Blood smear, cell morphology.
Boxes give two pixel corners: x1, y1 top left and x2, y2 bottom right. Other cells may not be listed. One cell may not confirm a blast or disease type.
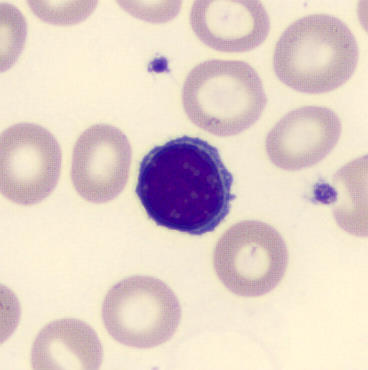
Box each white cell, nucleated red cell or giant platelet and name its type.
Lymphocyte: x1=134 y1=133 x2=236 y2=236